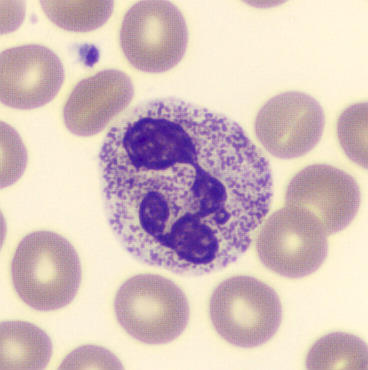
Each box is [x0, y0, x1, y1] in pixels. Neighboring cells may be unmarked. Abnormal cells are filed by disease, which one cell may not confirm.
Microscope photo of a blood film.
[94, 94, 276, 279]: neutrophil